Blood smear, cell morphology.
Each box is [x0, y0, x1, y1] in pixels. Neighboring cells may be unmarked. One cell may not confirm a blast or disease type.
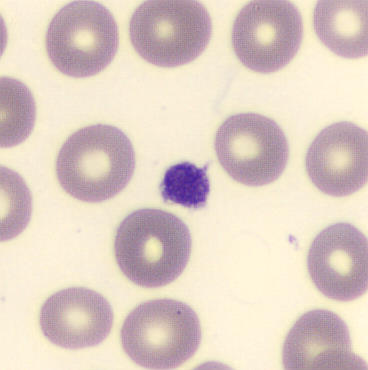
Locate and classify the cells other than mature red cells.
Giant platelet: [146, 157, 216, 217]